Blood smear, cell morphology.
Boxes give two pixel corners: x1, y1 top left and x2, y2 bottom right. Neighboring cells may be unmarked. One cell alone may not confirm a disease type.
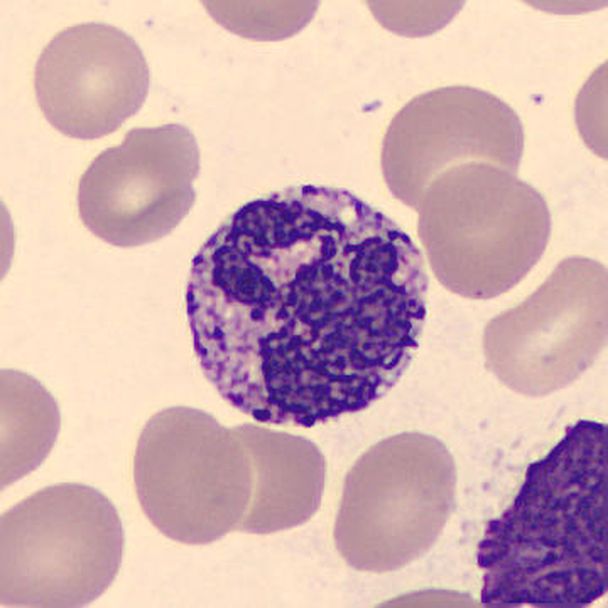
x1=158 y1=180 x2=422 y2=440: basophil